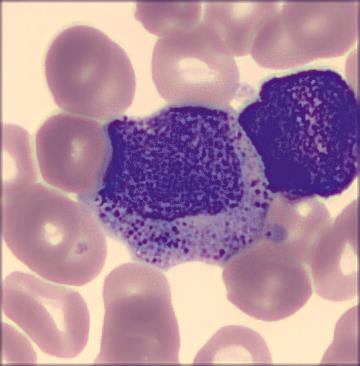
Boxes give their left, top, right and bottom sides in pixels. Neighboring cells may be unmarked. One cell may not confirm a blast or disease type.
Microscope photo of a blood film.
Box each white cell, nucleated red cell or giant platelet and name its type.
Promyelocyte: left=85, top=100, right=273, bottom=269
Myeloblast: left=240, top=75, right=349, bottom=212